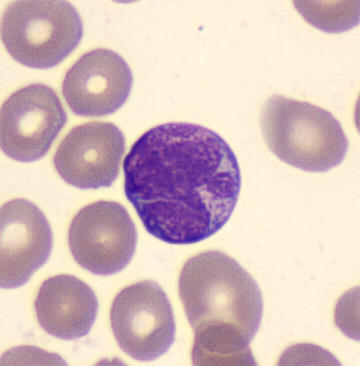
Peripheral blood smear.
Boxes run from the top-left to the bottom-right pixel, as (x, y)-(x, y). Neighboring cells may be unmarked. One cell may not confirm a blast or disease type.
(121, 117)-(244, 247): mantle cell lymphoma cell